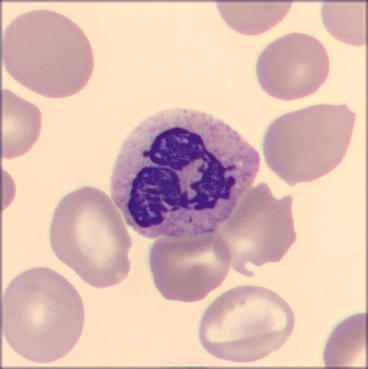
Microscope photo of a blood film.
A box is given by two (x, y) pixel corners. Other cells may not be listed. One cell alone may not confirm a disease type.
(108, 106)-(257, 242): neutrophil